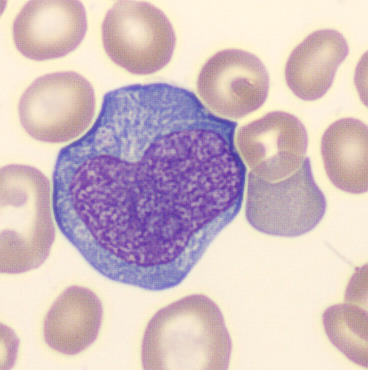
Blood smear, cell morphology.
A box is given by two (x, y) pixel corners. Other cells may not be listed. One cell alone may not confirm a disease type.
Hyperbasophilic/activated lymphocyte: (49, 73)-(249, 294)